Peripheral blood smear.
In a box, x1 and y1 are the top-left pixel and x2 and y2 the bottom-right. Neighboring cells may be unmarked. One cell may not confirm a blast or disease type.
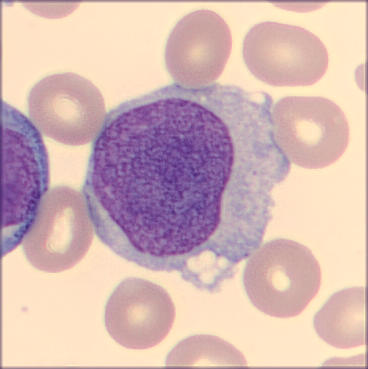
Monoblast: x1=82 y1=78 x2=286 y2=291